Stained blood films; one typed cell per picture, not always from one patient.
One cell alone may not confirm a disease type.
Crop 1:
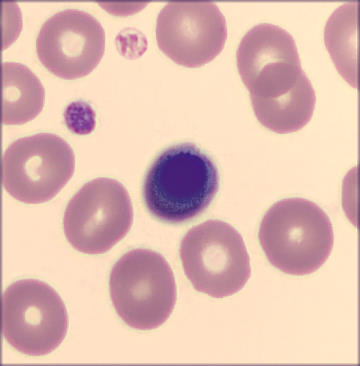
Erythroblast.
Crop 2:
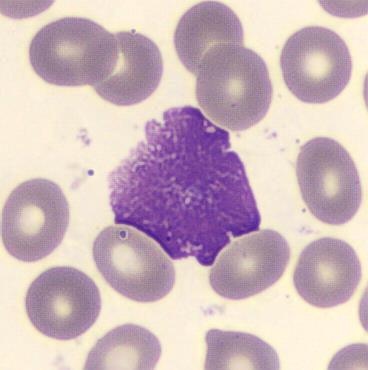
Lysed cell.
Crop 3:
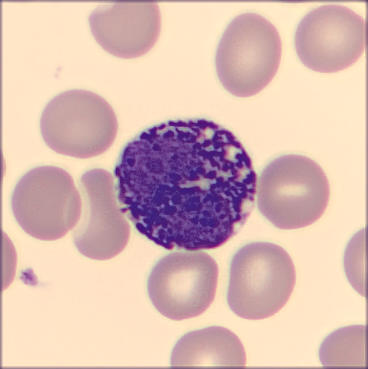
Basophil.